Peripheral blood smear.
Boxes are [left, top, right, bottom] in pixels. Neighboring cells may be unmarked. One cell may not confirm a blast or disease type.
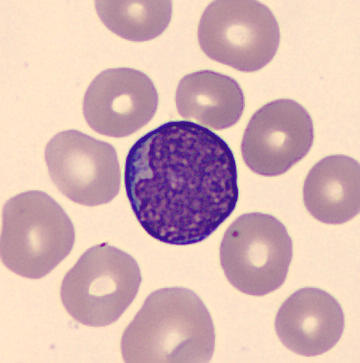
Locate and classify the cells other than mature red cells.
Lymphoblast: [123, 119, 239, 247]